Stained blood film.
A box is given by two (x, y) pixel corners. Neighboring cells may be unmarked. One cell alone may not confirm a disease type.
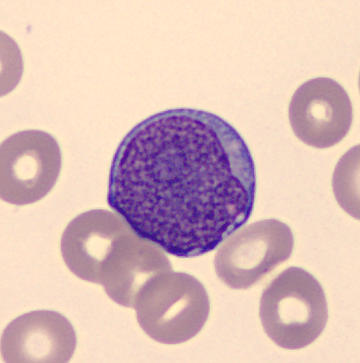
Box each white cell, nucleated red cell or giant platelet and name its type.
Myeloblast: (105, 105)-(258, 256)